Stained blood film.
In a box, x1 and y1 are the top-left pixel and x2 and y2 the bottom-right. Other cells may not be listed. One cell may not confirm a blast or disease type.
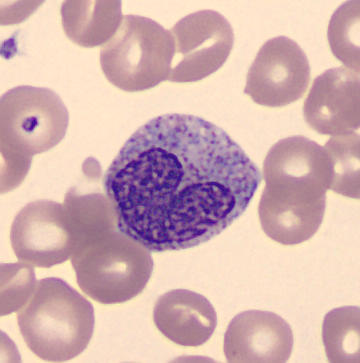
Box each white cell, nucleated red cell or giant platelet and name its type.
Metamyelocyte: x1=102 y1=111 x2=262 y2=256